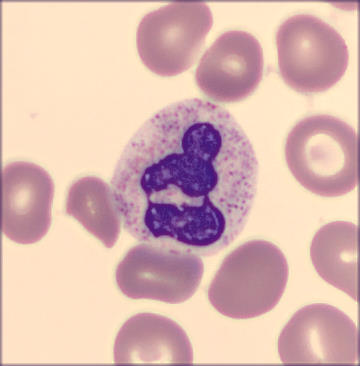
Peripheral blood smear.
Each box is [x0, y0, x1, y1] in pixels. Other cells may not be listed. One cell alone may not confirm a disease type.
Neutrophil: [109, 97, 259, 256]